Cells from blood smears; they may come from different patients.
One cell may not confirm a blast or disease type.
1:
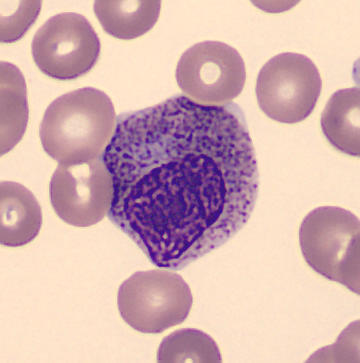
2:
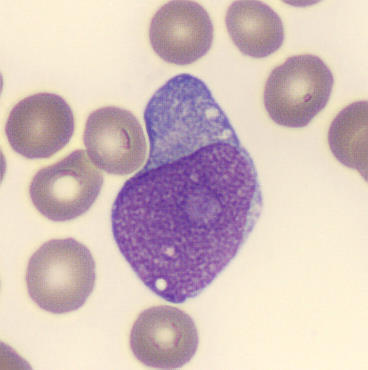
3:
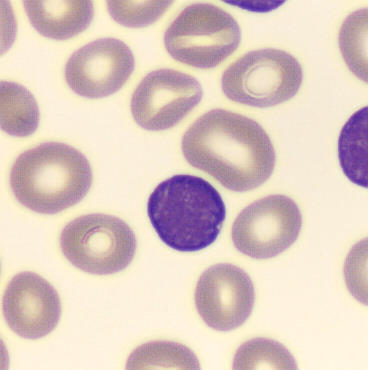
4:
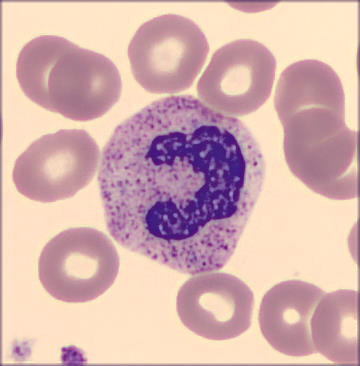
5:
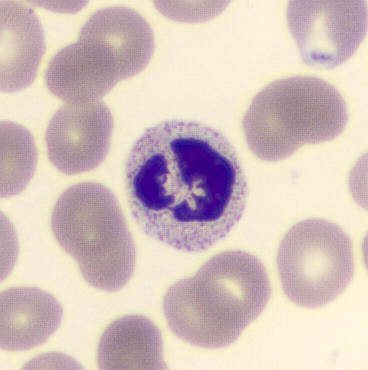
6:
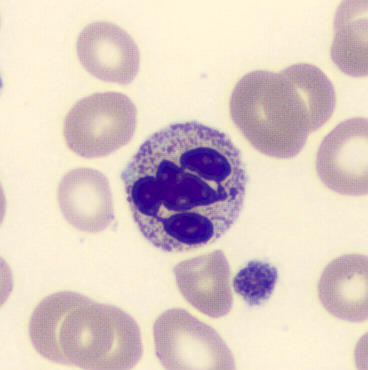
1: myelocyte
2: undifferentiated blast
3: follicular lymphoma cell
4: neutrophil
5: neutrophil
6: neutrophil